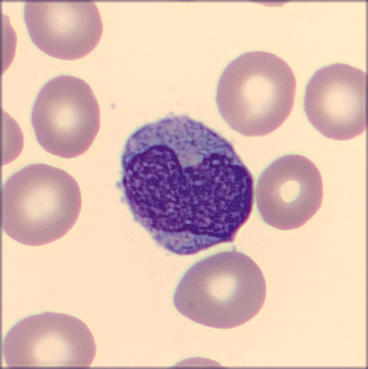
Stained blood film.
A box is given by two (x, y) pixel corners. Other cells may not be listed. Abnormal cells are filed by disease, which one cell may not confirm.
(116, 113)-(255, 259): monocyte